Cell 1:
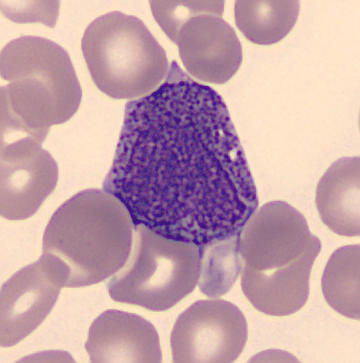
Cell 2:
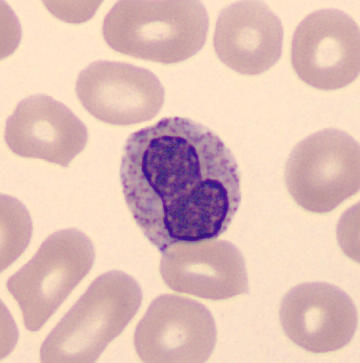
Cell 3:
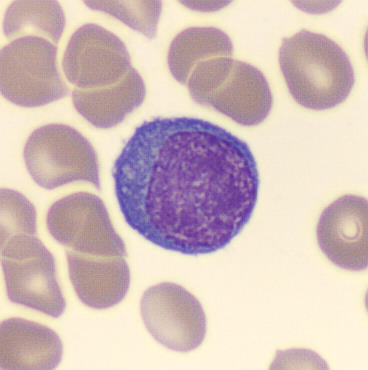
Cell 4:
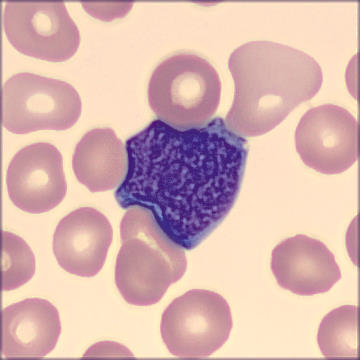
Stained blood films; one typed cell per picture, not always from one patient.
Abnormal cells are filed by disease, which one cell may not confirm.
Cell 1: promyelocyte
Cell 2: metamyelocyte
Cell 3: hyperbasophilic/activated lymphocyte
Cell 4: lymphoblast